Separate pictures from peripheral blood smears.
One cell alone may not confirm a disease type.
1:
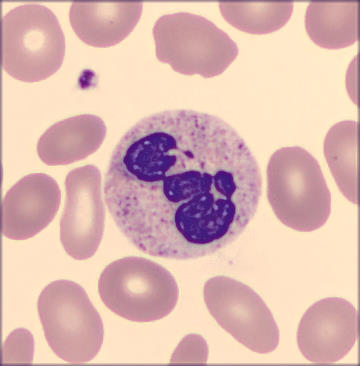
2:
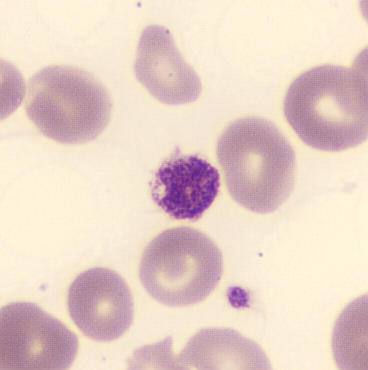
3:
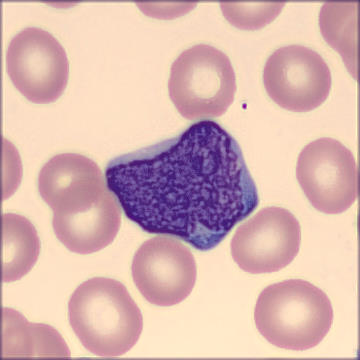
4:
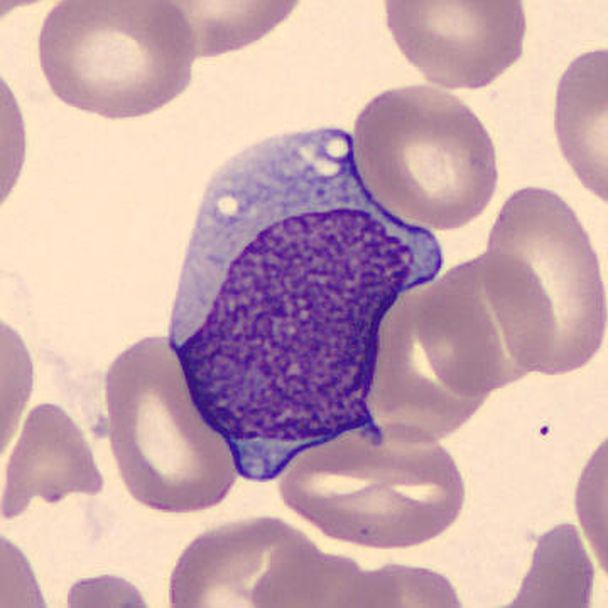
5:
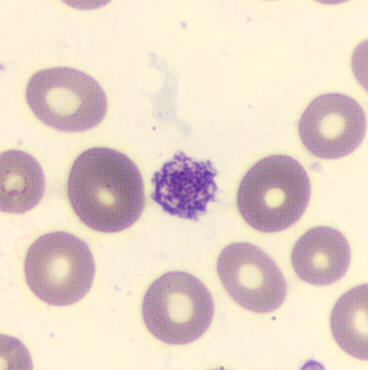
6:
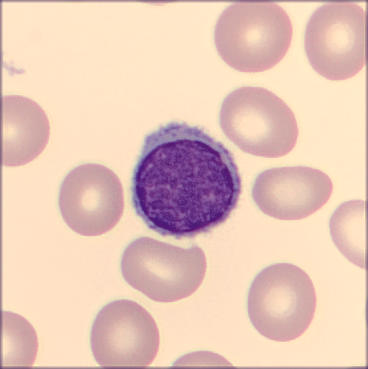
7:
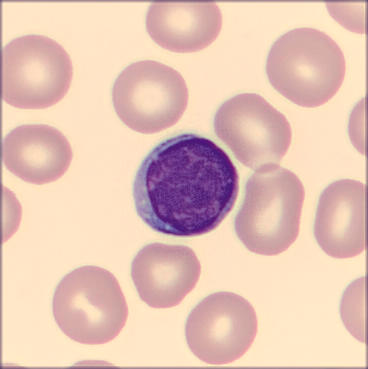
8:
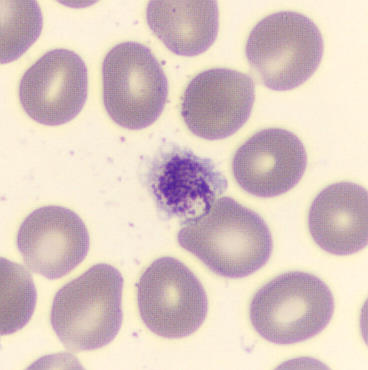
1: neutrophil
2: giant platelet
3: undifferentiated blast
4: myeloblast
5: giant platelet
6: marginal zone lymphoma cell
7: lymphocyte
8: giant platelet